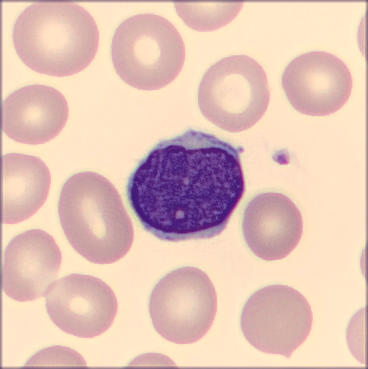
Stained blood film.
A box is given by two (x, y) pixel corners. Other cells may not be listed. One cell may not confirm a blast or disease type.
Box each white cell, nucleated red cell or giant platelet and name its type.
Sézary cell: (125, 126)-(246, 241)